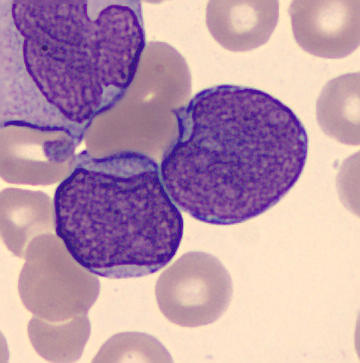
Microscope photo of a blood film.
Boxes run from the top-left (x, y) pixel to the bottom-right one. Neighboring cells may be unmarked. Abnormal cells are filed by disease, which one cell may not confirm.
3 cells are marked: myeloblast (3).
(0, 0) to (140, 150): myeloblast
(52, 150) to (182, 280): myeloblast
(158, 81) to (308, 226): myeloblast